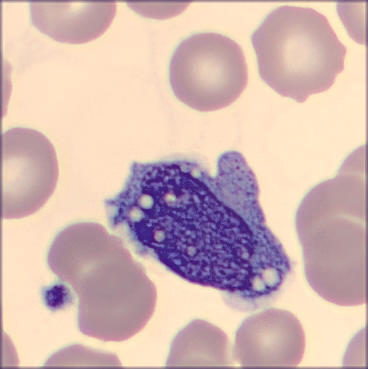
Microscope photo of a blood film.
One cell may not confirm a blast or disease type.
Classified as a monocyte.